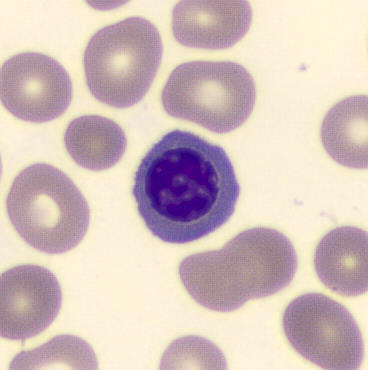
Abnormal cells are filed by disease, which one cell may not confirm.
Microscope photo of a blood film.
Erythroblast.